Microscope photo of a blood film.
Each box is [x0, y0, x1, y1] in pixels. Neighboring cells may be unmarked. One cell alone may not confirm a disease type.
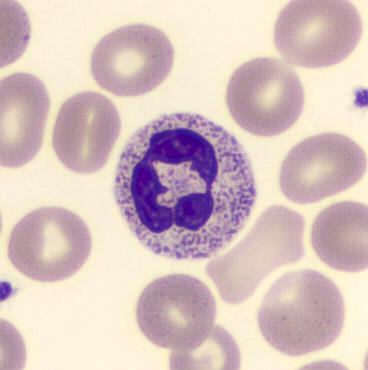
[112, 107, 257, 260]: neutrophil